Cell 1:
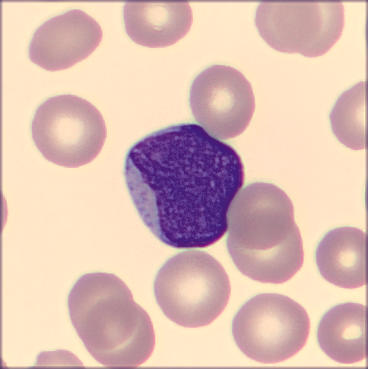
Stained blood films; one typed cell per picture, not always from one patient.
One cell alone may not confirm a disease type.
Lymphoblast.
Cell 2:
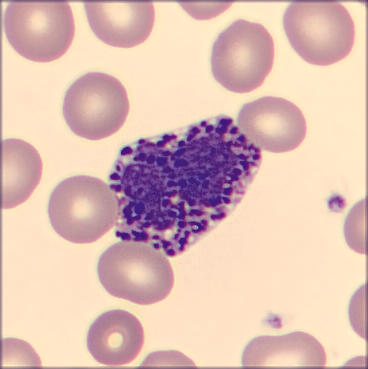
Basophil.